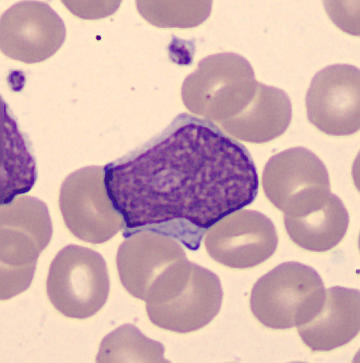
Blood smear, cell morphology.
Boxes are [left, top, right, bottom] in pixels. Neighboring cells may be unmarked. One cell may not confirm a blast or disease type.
[102, 110, 257, 249]: mantle cell lymphoma cell